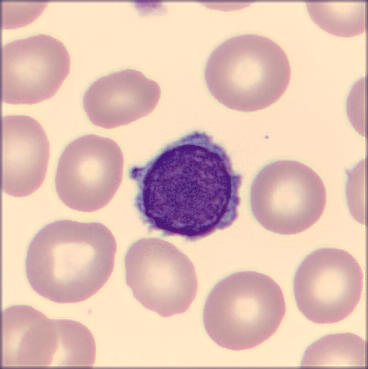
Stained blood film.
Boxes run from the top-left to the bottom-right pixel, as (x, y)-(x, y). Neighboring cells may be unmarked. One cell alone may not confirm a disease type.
Lymphocyte: (132, 127)-(242, 240)